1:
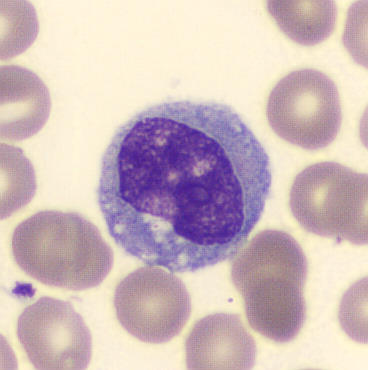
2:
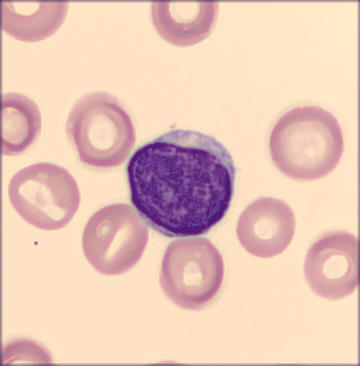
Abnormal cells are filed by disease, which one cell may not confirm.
Separate pictures from peripheral blood smears.
1: monocyte
2: chronic lymphocytic leukemia cell